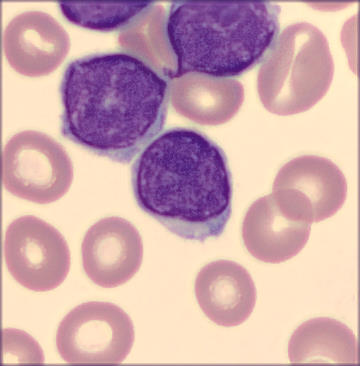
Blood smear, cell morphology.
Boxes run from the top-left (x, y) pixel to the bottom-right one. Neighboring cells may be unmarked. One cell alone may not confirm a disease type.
Chronic lymphocytic leukemia cell: (55, 48) to (168, 162)
Chronic lymphocytic leukemia cell: (130, 126) to (234, 242)
Chronic lymphocytic leukemia cell: (168, 0) to (265, 92)
3 cells are marked: chronic lymphocytic leukemia cell (3).